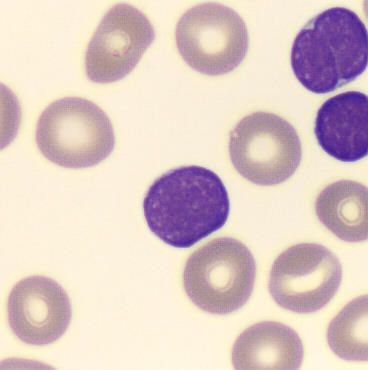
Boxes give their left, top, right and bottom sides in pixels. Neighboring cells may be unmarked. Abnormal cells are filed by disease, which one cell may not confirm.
Peripheral blood smear.
left=140, top=162, right=232, bottom=248: follicular lymphoma cell
left=287, top=4, right=367, bottom=93: follicular lymphoma cell